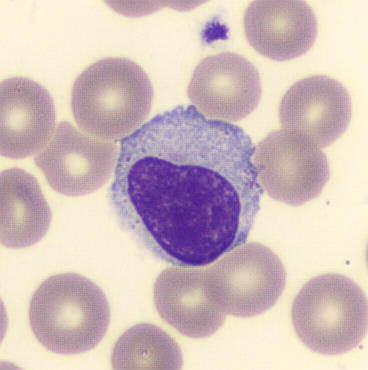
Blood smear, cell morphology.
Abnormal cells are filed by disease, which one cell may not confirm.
Classified as a hyperbasophilic/activated lymphocyte.